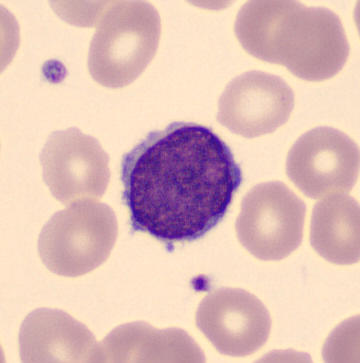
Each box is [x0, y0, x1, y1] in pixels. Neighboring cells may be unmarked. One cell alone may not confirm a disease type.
Blood smear, cell morphology.
Marginal zone lymphoma cell: [119, 120, 242, 244]